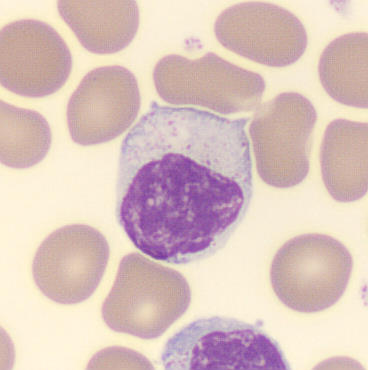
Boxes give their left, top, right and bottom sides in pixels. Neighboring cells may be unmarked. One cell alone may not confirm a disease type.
Stained blood film.
left=113, top=104, right=256, bottom=268: large granular lymphocyte
left=157, top=313, right=296, bottom=370: large granular lymphocyte